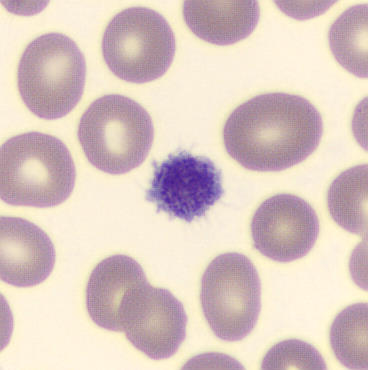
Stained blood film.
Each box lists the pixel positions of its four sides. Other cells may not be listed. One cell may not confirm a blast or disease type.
left=145, top=150, right=224, bottom=223: giant platelet